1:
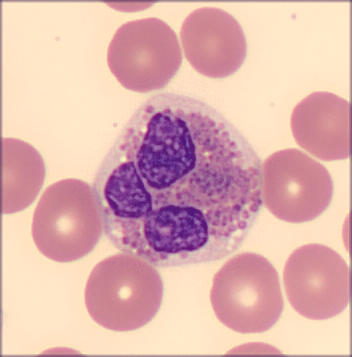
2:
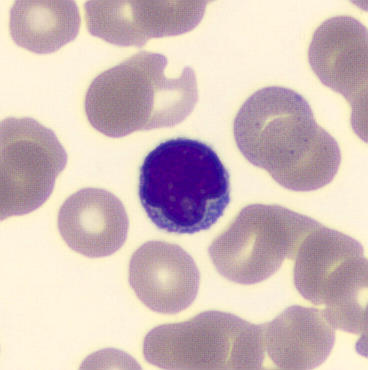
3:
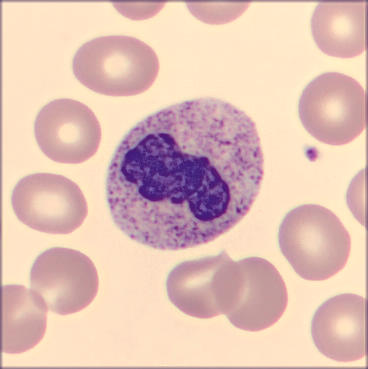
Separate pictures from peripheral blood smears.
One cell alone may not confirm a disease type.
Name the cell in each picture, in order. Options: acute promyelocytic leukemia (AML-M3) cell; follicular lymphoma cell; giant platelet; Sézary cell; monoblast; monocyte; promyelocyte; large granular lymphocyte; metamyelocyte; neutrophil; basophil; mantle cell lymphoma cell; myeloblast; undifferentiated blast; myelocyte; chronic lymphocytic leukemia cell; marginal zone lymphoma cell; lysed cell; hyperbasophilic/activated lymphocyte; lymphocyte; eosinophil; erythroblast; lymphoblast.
1: eosinophil
2: lymphocyte
3: neutrophil